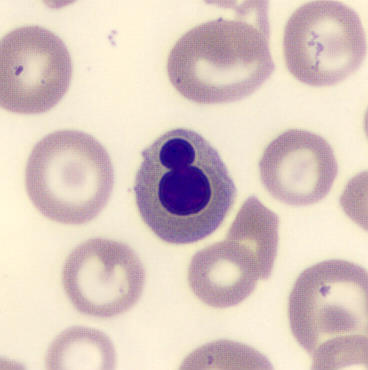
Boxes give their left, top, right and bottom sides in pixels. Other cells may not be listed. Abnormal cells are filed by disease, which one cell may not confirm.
Microscope photo of a blood film.
left=133, top=125, right=236, bottom=246: erythroblast